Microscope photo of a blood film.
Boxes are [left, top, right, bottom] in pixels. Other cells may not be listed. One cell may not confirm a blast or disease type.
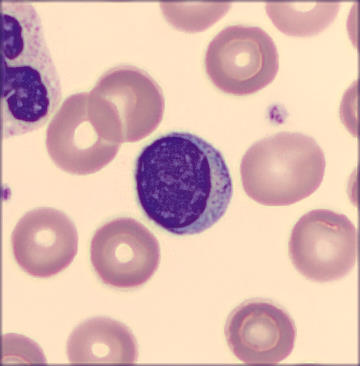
Lymphocyte: [132, 129, 233, 237]